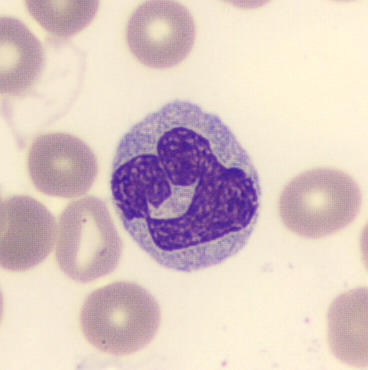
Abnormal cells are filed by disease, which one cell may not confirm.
Stained blood film.
The cell is a monocyte.